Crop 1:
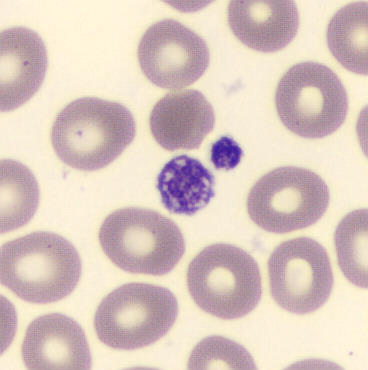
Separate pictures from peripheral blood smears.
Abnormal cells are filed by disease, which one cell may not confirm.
Giant platelet.
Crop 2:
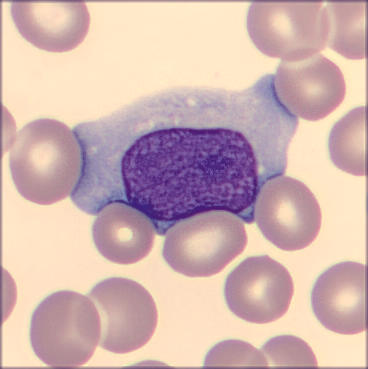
Hyperbasophilic/activated lymphocyte.